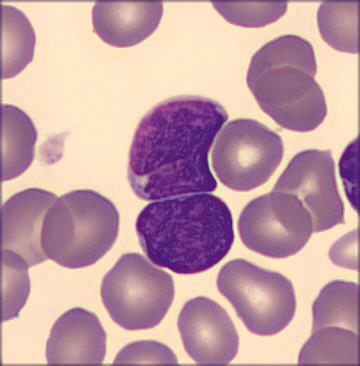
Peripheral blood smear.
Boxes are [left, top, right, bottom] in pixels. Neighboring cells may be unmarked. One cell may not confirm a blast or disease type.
[125, 95, 227, 203]: follicular lymphoma cell
[134, 192, 233, 273]: follicular lymphoma cell